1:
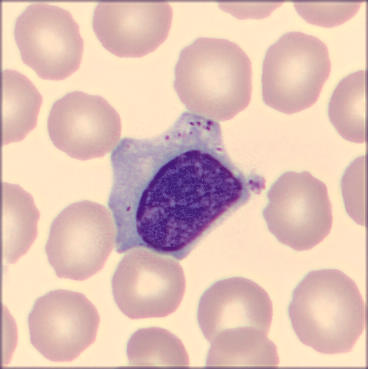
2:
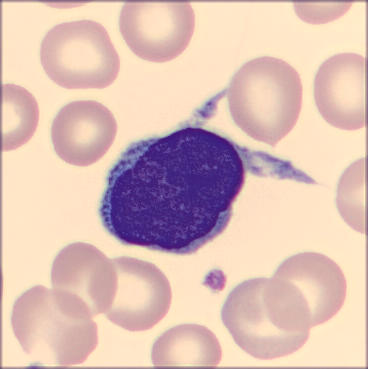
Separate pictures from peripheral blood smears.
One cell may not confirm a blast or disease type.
1: large granular lymphocyte
2: Sézary cell